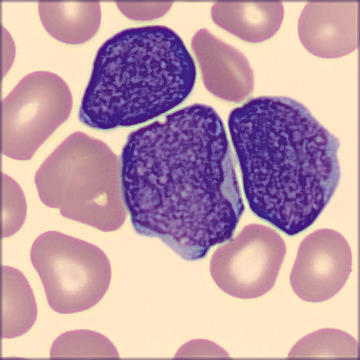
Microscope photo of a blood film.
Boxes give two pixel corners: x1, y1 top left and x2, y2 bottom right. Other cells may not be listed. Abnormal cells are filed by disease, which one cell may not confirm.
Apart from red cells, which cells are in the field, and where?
3 cells are marked: undifferentiated blast (3).
Undifferentiated blast: x1=70 y1=21 x2=200 y2=135
Undifferentiated blast: x1=120 y1=104 x2=245 y2=259
Undifferentiated blast: x1=228 y1=94 x2=342 y2=235